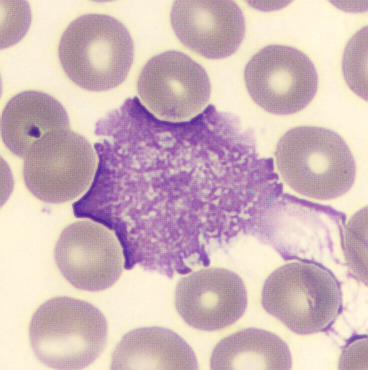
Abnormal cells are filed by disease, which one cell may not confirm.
Microscope photo of a blood film.
Lysed cell.